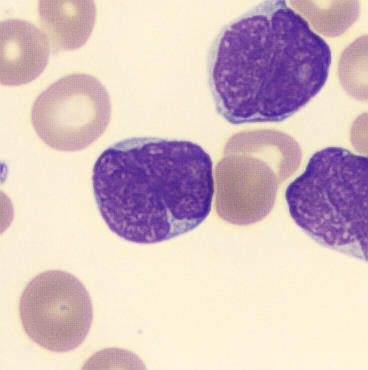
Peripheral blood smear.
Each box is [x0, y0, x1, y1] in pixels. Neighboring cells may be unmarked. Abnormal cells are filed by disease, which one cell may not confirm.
3 cells are marked: mantle cell lymphoma cell (3).
Mantle cell lymphoma cell: [90, 133, 214, 246]
Mantle cell lymphoma cell: [206, 0, 330, 128]
Mantle cell lymphoma cell: [265, 147, 368, 253]